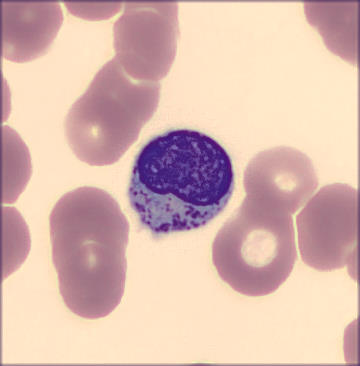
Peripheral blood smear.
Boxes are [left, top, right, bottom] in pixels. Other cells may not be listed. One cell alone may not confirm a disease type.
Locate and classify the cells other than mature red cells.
Large granular lymphocyte: [126, 125, 235, 237]